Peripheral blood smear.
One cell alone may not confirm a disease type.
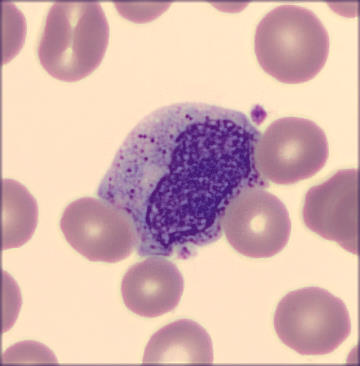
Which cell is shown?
Metamyelocyte.